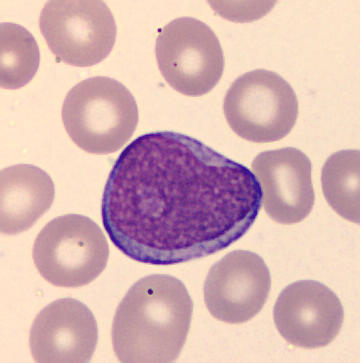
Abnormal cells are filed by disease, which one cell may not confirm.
Microscope photo of a blood film.
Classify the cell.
This is a lymphoblast.